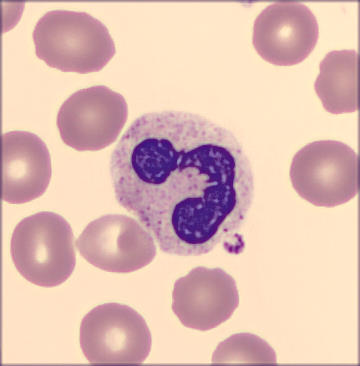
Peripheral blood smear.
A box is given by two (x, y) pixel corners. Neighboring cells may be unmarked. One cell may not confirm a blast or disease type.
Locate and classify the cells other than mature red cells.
Neutrophil: (109, 107)-(254, 257)